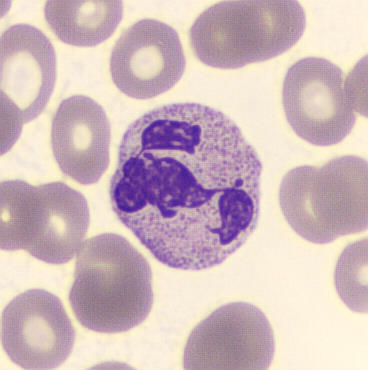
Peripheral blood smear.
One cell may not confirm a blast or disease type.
The cell is a neutrophil.